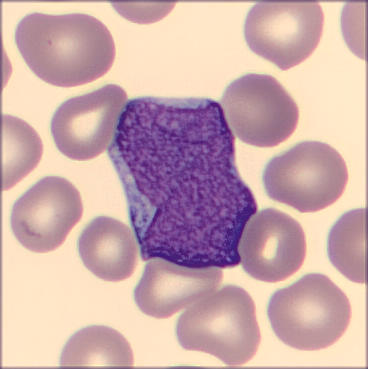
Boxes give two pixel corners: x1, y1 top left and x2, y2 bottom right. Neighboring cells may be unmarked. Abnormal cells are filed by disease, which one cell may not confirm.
Microscope photo of a blood film.
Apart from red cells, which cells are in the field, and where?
Myeloblast: x1=106 y1=95 x2=256 y2=274